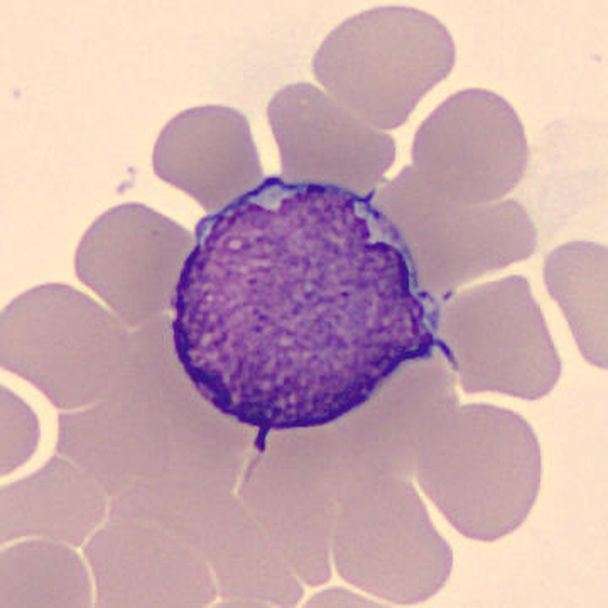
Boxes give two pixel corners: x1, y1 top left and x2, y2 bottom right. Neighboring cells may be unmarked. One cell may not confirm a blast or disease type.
Stained blood film.
Myeloblast: x1=169 y1=172 x2=432 y2=430